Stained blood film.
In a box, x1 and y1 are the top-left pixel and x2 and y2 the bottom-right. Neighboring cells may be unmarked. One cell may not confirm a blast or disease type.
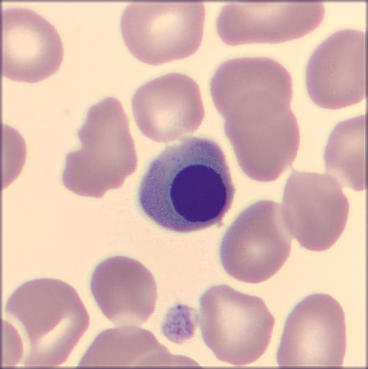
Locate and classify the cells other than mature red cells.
Erythroblast: x1=138 y1=137 x2=234 y2=233